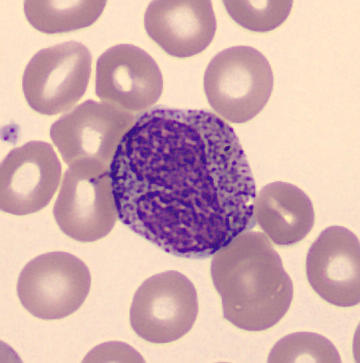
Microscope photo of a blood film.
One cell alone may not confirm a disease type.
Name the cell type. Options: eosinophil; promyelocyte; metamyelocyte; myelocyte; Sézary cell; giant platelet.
The cell is a metamyelocyte.